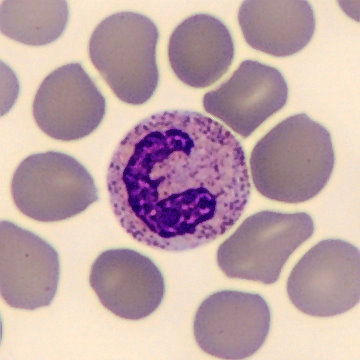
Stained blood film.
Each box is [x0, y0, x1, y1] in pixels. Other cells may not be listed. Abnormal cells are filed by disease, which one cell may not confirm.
Neutrophil: [102, 106, 251, 254]